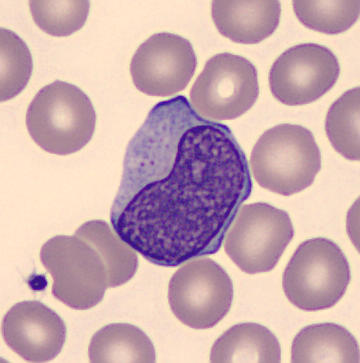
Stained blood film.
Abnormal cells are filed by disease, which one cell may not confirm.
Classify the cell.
This is a hyperbasophilic/activated lymphocyte.